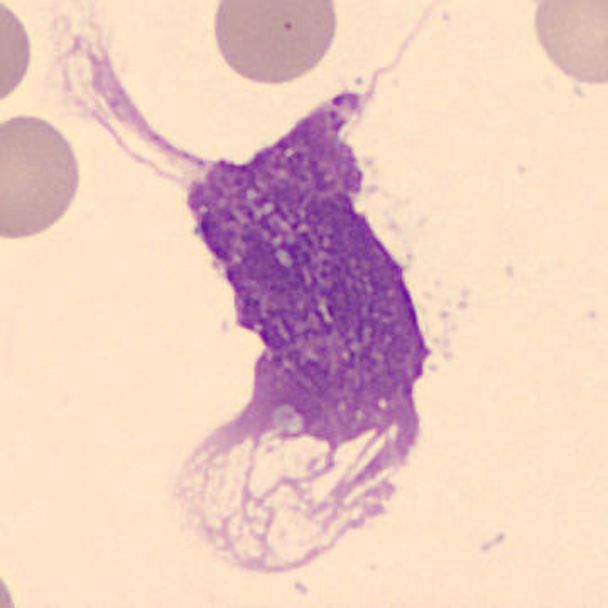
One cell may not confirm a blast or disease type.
Stained blood film.
This is a lysed cell.